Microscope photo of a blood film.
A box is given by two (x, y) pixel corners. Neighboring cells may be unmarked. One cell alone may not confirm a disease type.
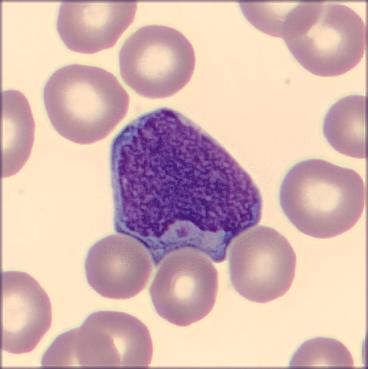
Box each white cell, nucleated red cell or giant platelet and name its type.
Myeloblast: (106, 107)-(261, 267)